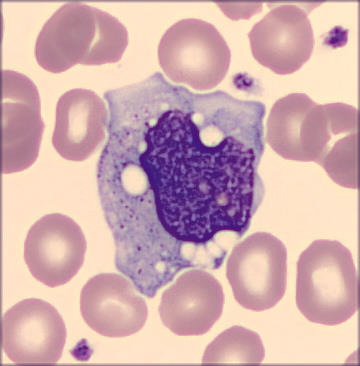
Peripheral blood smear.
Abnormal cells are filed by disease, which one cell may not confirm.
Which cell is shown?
Monocyte.